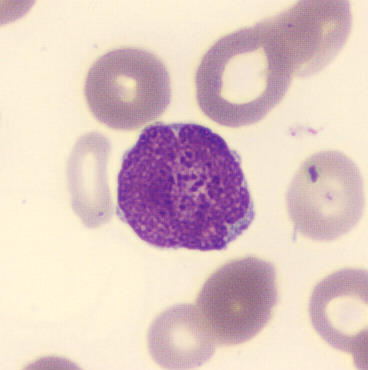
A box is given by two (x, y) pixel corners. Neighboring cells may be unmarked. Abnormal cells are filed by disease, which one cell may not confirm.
Peripheral blood smear.
Myeloblast: (112, 119)-(257, 256)